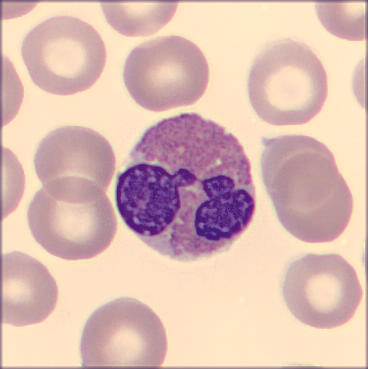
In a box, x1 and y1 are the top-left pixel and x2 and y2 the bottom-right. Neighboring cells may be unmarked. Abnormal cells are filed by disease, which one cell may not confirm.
Blood smear, cell morphology.
Eosinophil: x1=114 y1=112 x2=257 y2=263